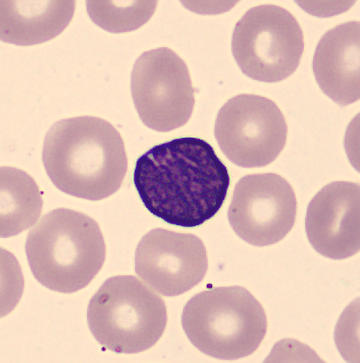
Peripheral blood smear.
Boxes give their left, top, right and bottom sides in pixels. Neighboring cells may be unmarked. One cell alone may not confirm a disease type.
Follicular lymphoma cell: left=133, top=134, right=228, bottom=227